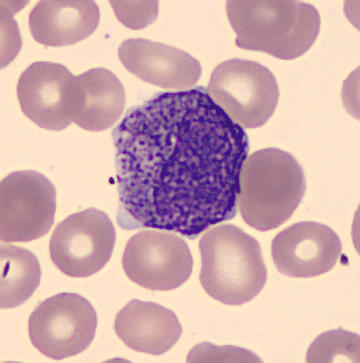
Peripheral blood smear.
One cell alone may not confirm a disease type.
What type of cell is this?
Myelocyte.